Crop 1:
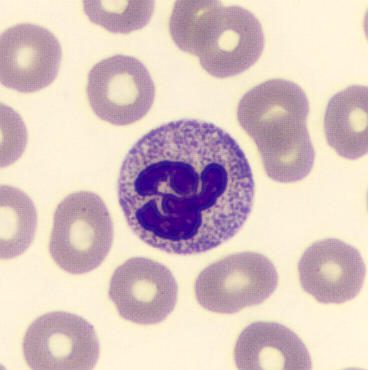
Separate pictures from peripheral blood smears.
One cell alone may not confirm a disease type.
Neutrophil.
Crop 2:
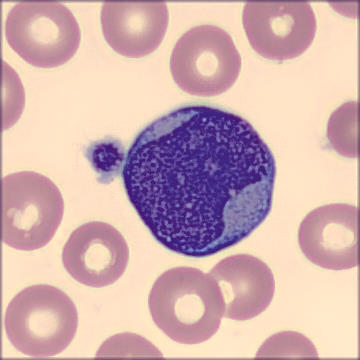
Myeloblast.
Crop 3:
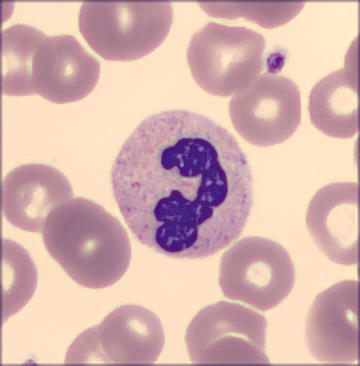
Neutrophil.